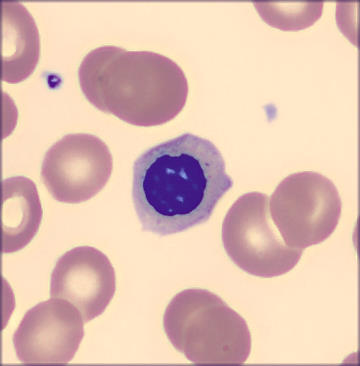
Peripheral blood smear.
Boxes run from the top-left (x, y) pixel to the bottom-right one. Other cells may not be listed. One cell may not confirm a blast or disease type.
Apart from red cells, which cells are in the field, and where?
Erythroblast: (129, 133) to (229, 236)